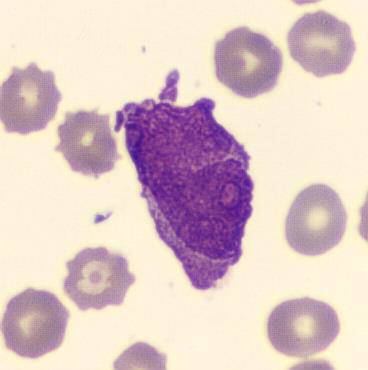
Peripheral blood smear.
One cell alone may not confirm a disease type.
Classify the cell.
Acute promyelocytic leukemia (AML-M3) cell.